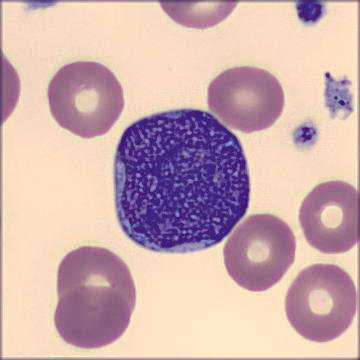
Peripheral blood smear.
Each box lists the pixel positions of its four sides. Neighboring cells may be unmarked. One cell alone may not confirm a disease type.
Undifferentiated blast: left=111, top=106, right=252, bottom=254